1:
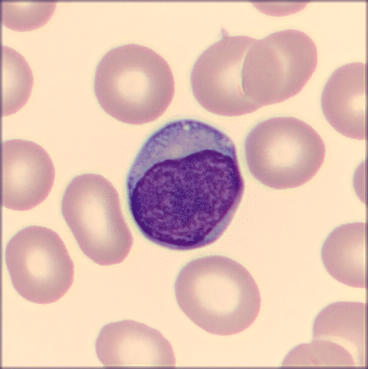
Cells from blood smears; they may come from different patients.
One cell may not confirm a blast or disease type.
Lymphocyte.
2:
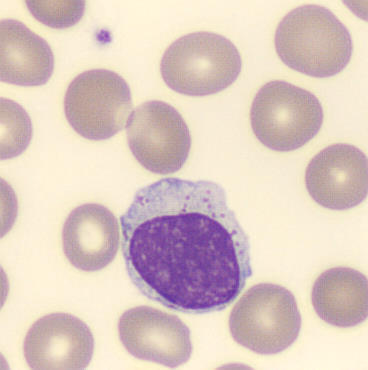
Large granular lymphocyte.
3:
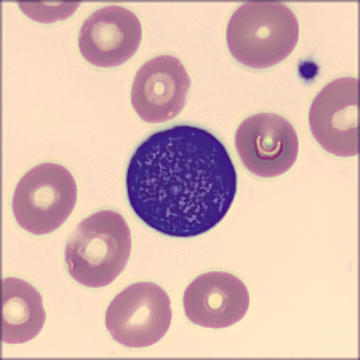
Lymphoblast.
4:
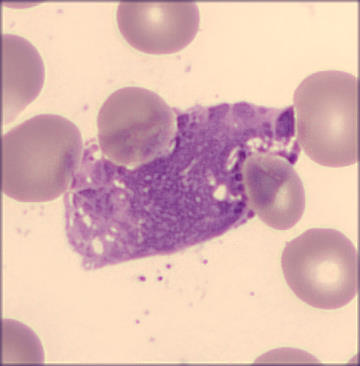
Lysed cell.